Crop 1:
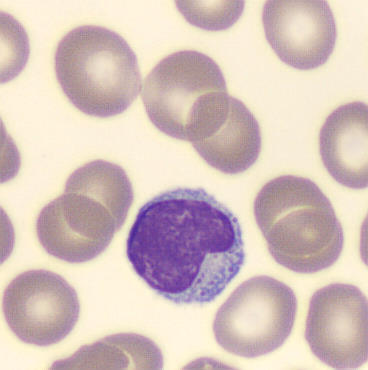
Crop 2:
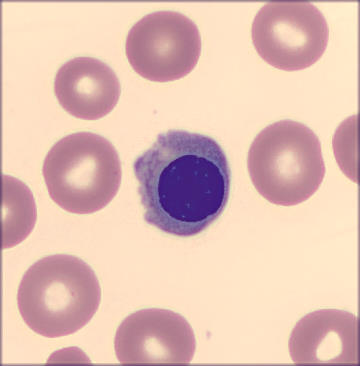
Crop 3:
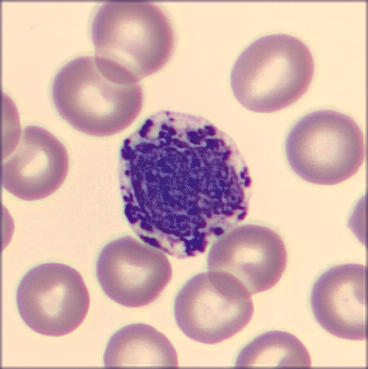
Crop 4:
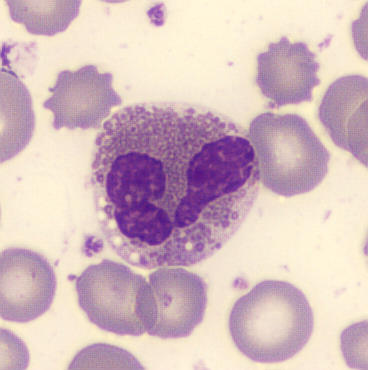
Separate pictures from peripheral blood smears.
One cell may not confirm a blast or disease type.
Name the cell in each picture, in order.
Crop 1: large granular lymphocyte
Crop 2: erythroblast
Crop 3: basophil
Crop 4: eosinophil